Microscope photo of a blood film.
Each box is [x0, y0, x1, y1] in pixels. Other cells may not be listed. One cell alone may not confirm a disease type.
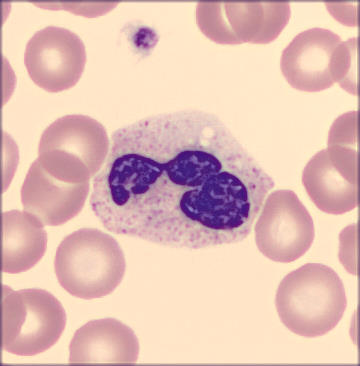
Neutrophil: [90, 106, 272, 252]